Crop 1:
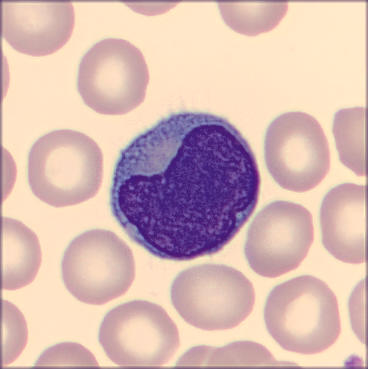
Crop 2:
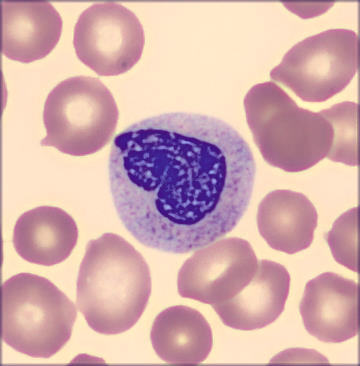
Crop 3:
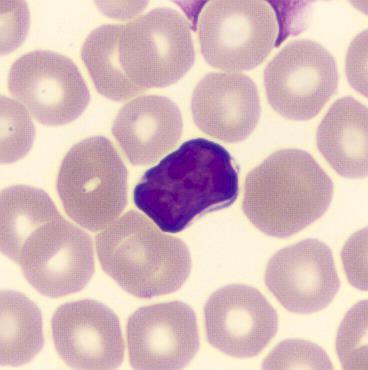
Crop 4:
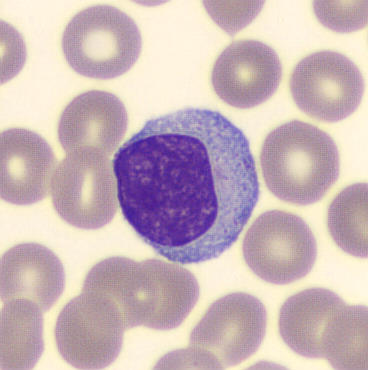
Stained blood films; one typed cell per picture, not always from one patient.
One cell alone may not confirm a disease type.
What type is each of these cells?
Crop 1: Sézary cell
Crop 2: metamyelocyte
Crop 3: follicular lymphoma cell
Crop 4: hyperbasophilic/activated lymphocyte